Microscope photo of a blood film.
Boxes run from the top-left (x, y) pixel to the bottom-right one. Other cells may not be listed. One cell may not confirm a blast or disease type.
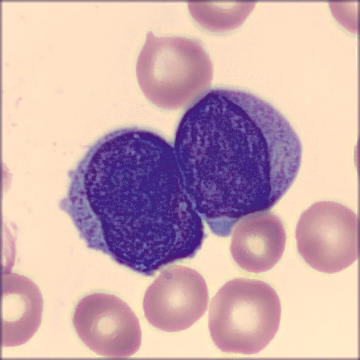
(61, 124) to (205, 277): acute promyelocytic leukemia (AML-M3) cell
(173, 85) to (303, 236): acute promyelocytic leukemia (AML-M3) cell